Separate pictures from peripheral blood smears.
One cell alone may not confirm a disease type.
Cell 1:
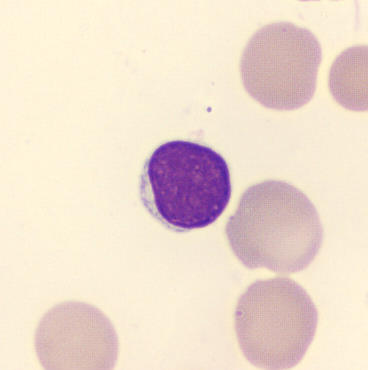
Follicular lymphoma cell.
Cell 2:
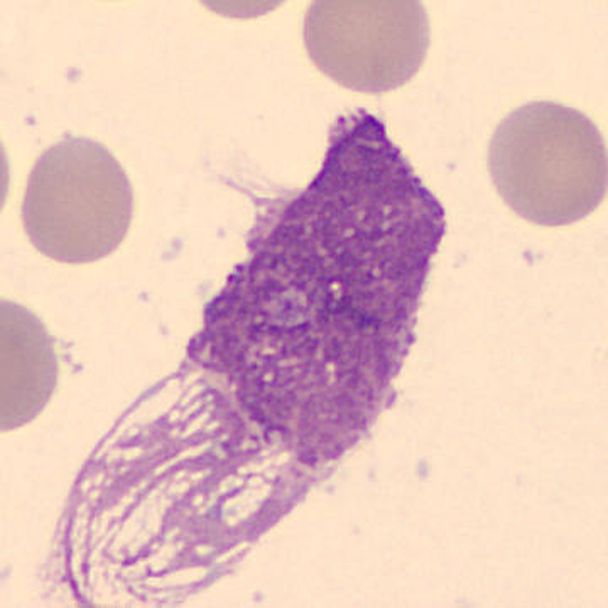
Lysed cell.
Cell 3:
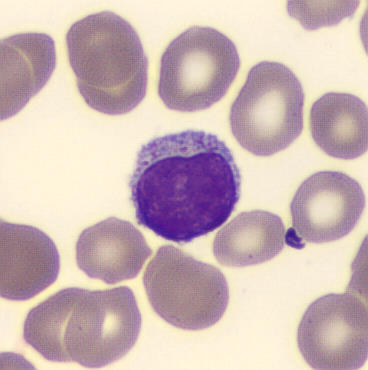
Large granular lymphocyte.
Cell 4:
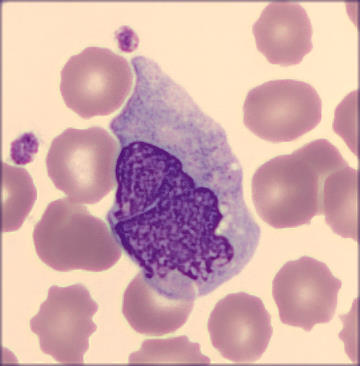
Monocyte.
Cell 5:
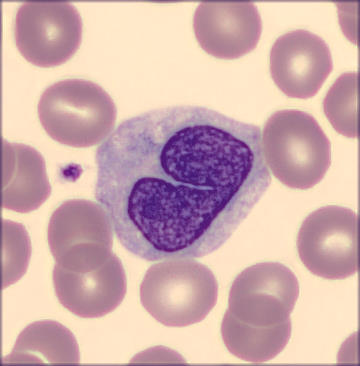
Monocyte.
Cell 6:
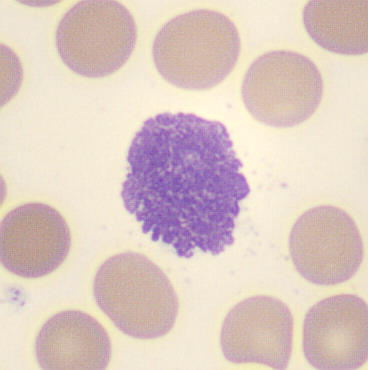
Lysed cell.